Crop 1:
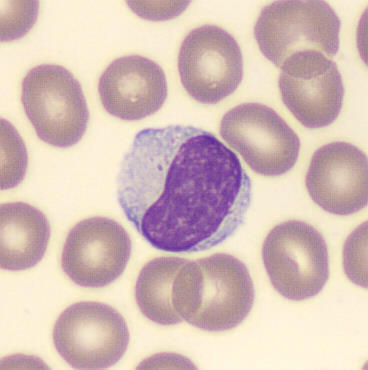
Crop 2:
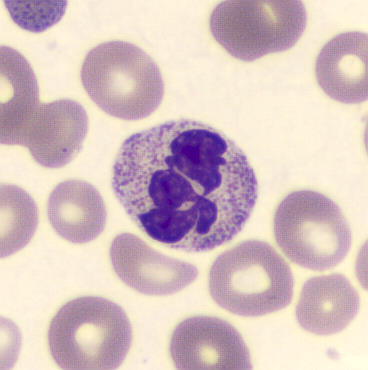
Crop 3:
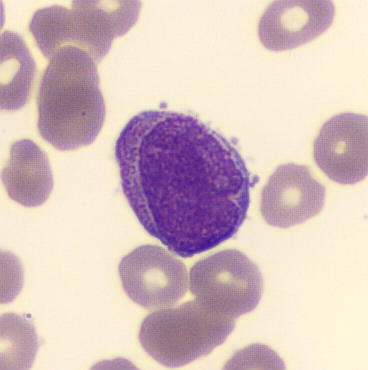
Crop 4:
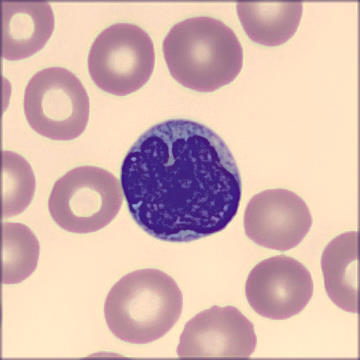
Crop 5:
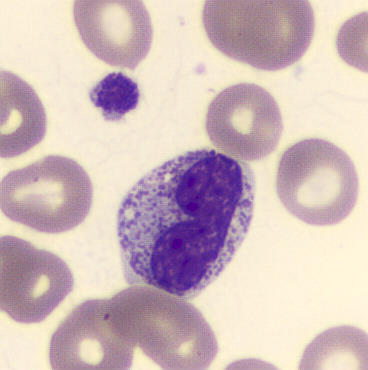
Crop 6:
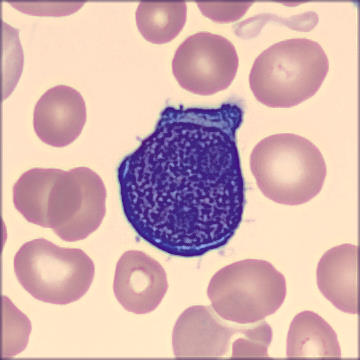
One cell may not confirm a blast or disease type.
Cells from blood smears; they may come from different patients.
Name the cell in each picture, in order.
Crop 1: large granular lymphocyte
Crop 2: neutrophil
Crop 3: acute promyelocytic leukemia (AML-M3) cell
Crop 4: undifferentiated blast
Crop 5: metamyelocyte
Crop 6: lymphoblast